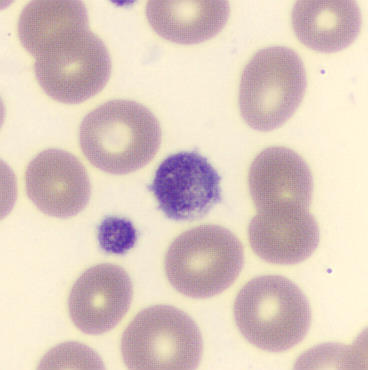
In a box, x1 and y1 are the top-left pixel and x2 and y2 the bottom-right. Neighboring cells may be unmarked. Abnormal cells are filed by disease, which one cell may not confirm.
Blood smear, cell morphology.
Giant platelet: x1=149 y1=150 x2=223 y2=220